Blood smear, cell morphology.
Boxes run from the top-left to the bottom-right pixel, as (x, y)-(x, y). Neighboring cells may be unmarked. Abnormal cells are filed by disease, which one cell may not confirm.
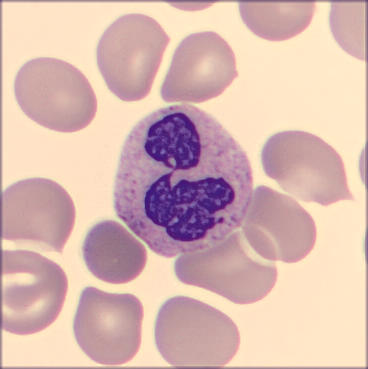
Neutrophil: (110, 103)-(252, 258)